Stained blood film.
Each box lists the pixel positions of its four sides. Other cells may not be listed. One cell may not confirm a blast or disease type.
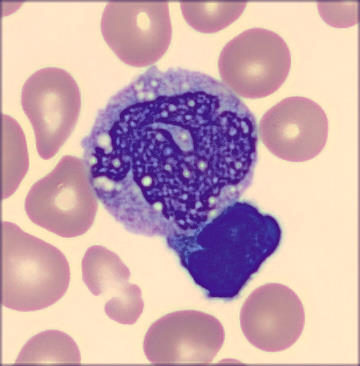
Monocyte: left=80, top=63, right=264, bottom=254
Lymphocyte: left=166, top=196, right=283, bottom=301